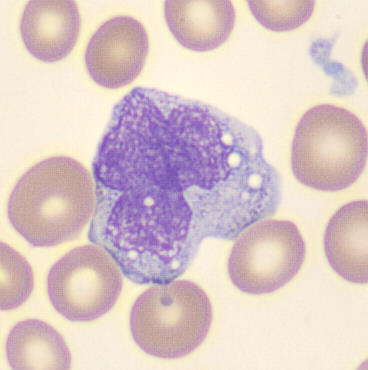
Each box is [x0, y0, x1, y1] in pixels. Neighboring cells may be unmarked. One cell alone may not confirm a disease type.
Microscope photo of a blood film.
[81, 80, 279, 287]: monocyte